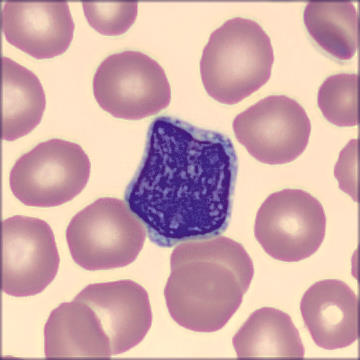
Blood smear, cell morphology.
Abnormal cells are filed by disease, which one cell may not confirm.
Cell type: chronic lymphocytic leukemia cell.